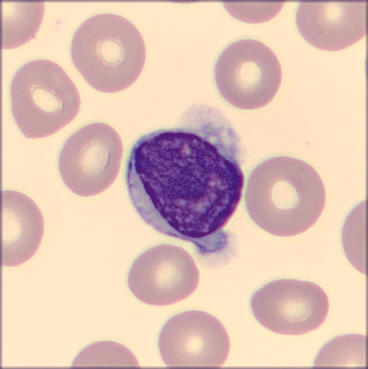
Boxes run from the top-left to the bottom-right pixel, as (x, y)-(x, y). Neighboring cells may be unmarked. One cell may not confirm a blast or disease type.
Peripheral blood smear.
(123, 104)-(246, 256): chronic lymphocytic leukemia cell